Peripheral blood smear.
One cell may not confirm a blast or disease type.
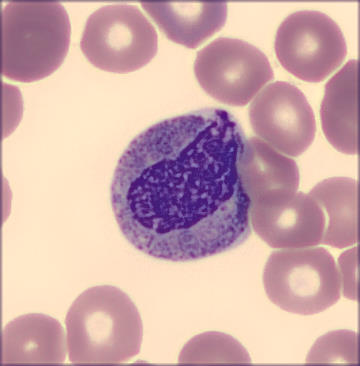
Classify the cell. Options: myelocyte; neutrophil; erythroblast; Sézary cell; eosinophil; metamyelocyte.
Neutrophil.